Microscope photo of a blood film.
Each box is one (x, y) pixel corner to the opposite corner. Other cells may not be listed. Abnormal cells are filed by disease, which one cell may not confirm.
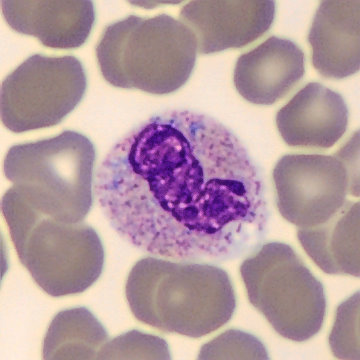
(91, 103) to (270, 265): neutrophil